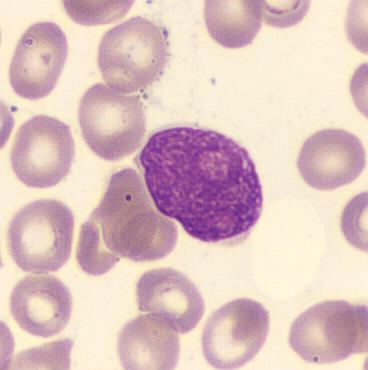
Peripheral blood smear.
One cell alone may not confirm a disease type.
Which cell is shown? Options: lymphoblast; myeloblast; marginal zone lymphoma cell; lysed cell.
The cell is a lymphoblast.